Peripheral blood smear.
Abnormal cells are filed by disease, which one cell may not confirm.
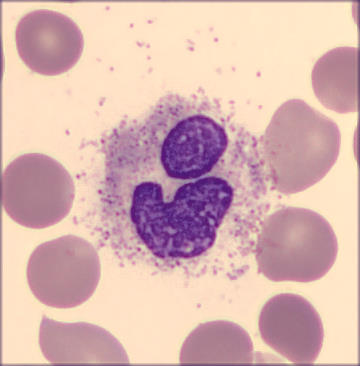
This is a lysed cell.